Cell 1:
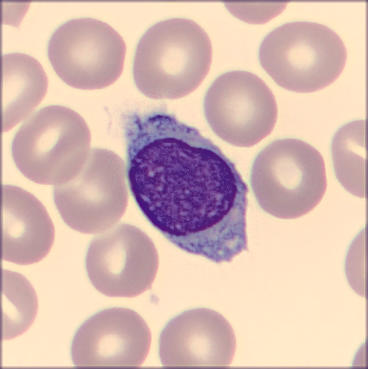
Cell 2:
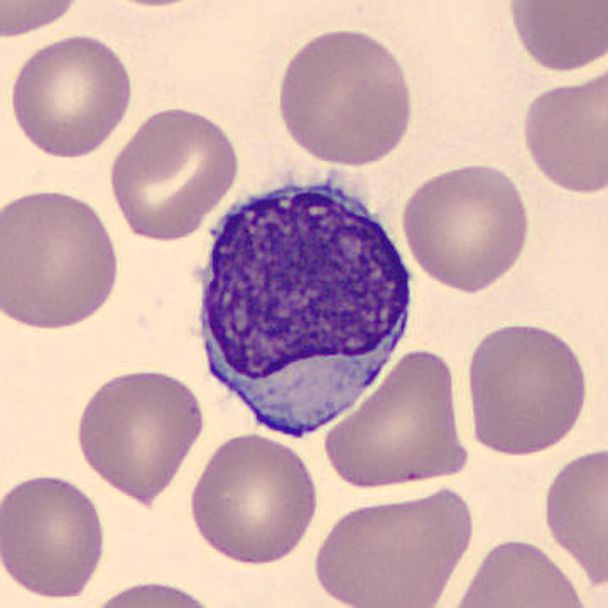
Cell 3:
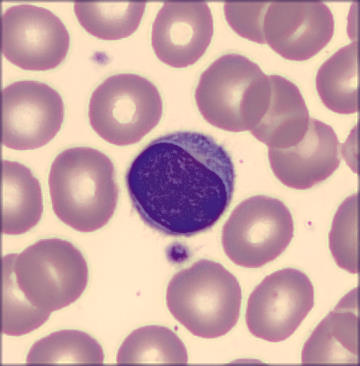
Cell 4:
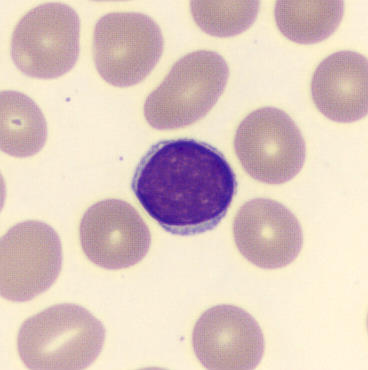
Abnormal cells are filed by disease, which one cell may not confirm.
Cells from blood smears; they may come from different patients.
Cell 1: marginal zone lymphoma cell
Cell 2: marginal zone lymphoma cell
Cell 3: large granular lymphocyte
Cell 4: chronic lymphocytic leukemia cell